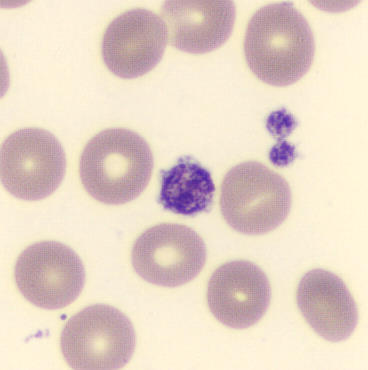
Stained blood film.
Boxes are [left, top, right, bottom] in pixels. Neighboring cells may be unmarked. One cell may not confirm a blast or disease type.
Giant platelet: [153, 137, 223, 219]